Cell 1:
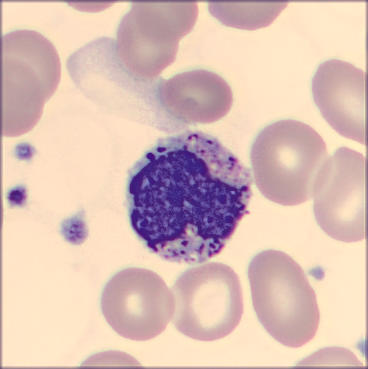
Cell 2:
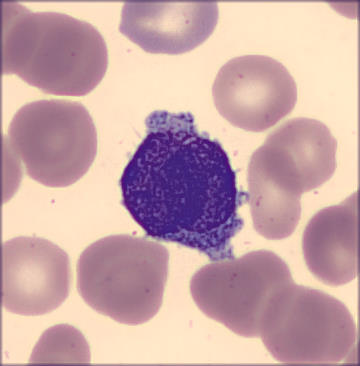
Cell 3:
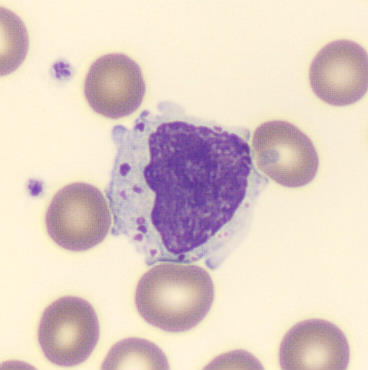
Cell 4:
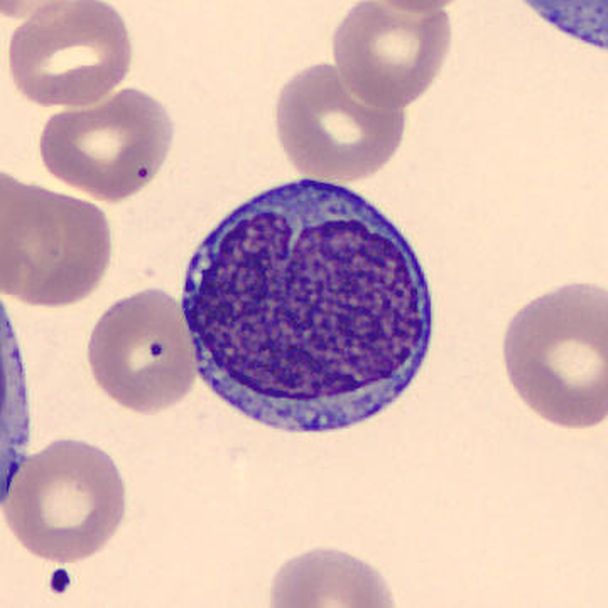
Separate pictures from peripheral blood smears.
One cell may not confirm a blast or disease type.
Cell 1: basophil
Cell 2: acute promyelocytic leukemia (AML-M3) cell
Cell 3: large granular lymphocyte
Cell 4: monoblast